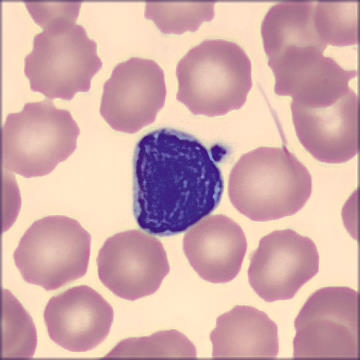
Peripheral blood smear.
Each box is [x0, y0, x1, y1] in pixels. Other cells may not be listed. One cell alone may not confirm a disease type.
[130, 125, 222, 236]: chronic lymphocytic leukemia cell